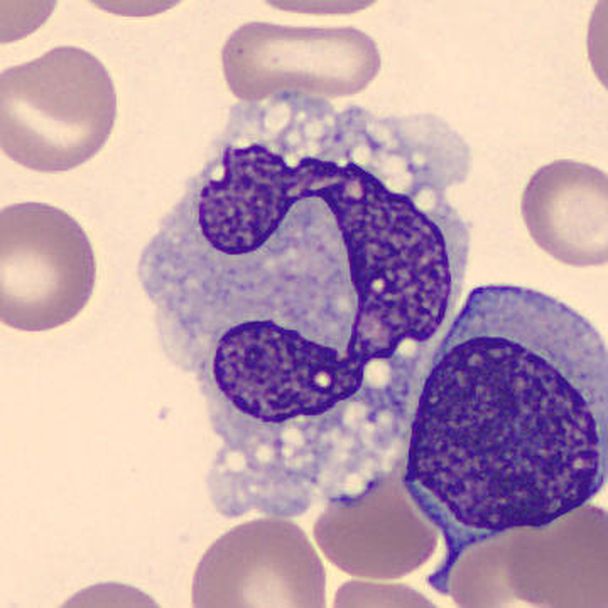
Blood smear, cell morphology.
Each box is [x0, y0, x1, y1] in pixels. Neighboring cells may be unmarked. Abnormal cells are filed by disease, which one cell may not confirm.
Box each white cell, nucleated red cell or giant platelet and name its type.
Monocyte: [142, 88, 471, 529]
Lymphocyte: [432, 262, 588, 558]